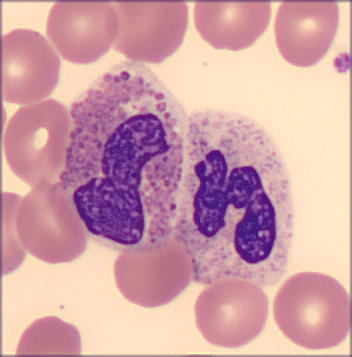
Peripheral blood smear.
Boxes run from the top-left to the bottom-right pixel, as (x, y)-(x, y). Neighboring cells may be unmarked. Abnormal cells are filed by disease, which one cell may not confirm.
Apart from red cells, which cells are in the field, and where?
Eosinophil: (56, 62)-(189, 251)
Eosinophil: (174, 109)-(297, 288)